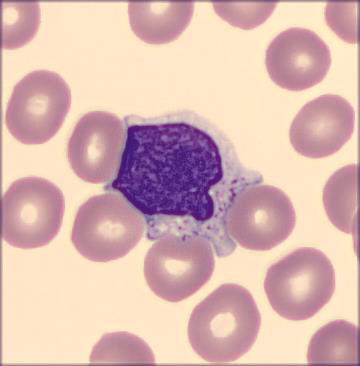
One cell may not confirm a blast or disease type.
Microscope photo of a blood film.
Cell type: large granular lymphocyte.